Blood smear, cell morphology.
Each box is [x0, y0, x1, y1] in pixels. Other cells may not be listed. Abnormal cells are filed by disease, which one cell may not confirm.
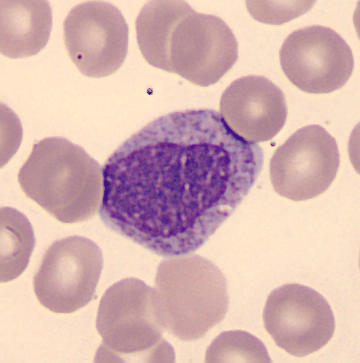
Myelocyte: [95, 107, 260, 258]